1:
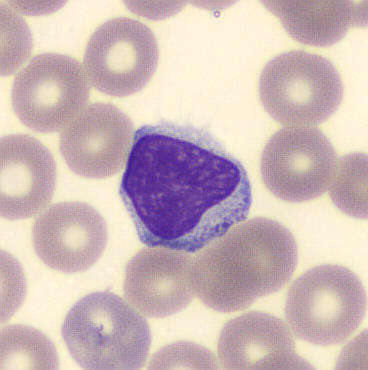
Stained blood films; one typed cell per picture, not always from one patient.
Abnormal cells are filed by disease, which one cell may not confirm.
Lymphocyte.
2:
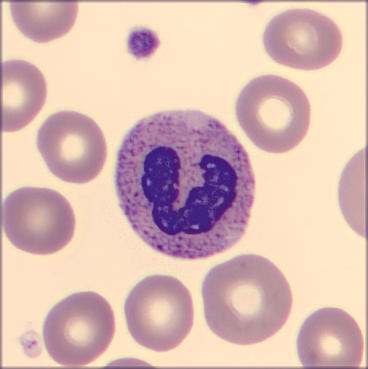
Neutrophil.
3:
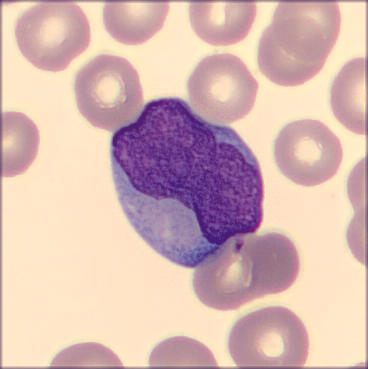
Myeloblast.
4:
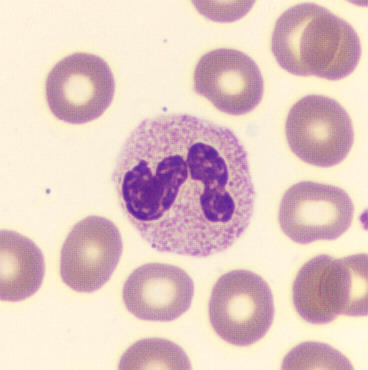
Neutrophil.